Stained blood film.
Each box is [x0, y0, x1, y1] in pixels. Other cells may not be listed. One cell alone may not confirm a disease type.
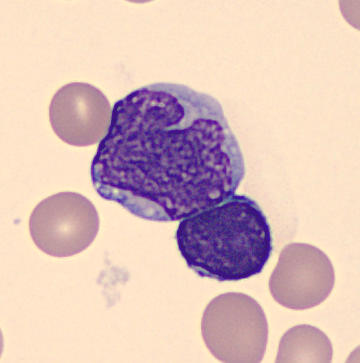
Lymphoblast: [88, 80, 245, 223]
Lymphocyte: [167, 195, 295, 280]